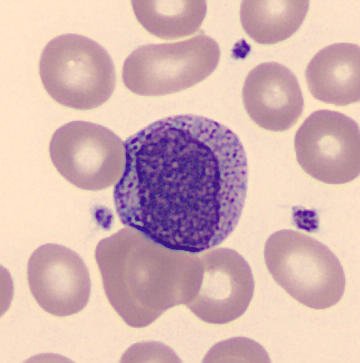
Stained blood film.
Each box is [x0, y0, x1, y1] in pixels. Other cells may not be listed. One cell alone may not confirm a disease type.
Myelocyte: [112, 113, 251, 254]